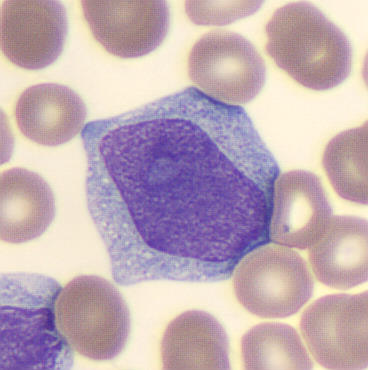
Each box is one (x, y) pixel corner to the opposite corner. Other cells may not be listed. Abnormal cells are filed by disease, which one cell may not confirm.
Stained blood film.
Monoblast: (0, 269) to (76, 369)
Monoblast: (80, 83) to (281, 293)